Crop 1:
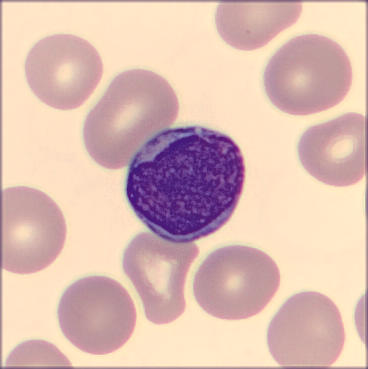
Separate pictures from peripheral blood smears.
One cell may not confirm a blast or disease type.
Lymphoblast.
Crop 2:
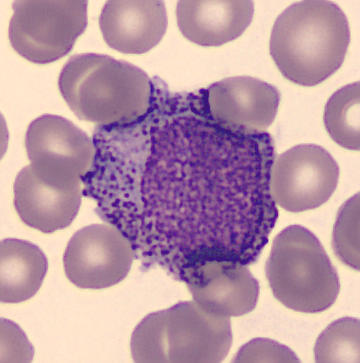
Promyelocyte.
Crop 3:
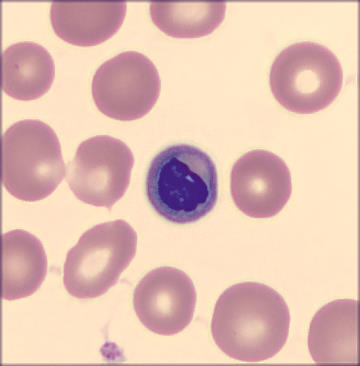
Erythroblast.